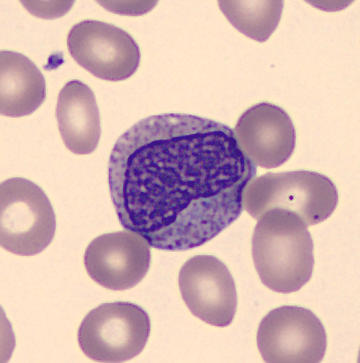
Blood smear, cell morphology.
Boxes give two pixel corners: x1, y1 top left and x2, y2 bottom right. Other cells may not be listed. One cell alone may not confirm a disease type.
Metamyelocyte: x1=104 y1=110 x2=252 y2=254